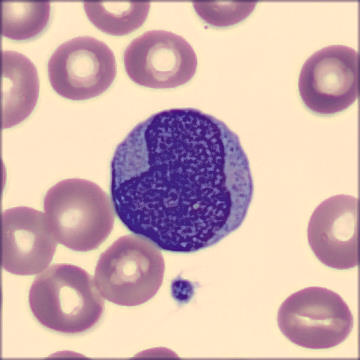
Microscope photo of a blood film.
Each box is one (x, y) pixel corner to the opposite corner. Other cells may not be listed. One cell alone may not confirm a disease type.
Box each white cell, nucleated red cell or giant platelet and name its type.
Acute promyelocytic leukemia (AML-M3) cell: (108, 104) to (255, 252)